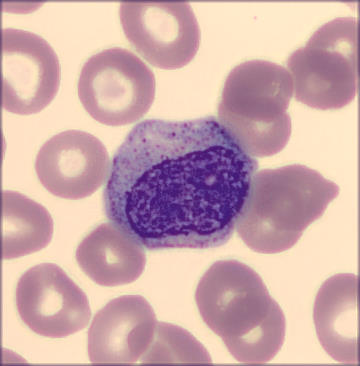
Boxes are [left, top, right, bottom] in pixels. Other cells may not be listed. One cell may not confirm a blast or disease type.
Peripheral blood smear.
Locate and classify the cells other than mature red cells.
Myelocyte: [100, 115, 255, 253]